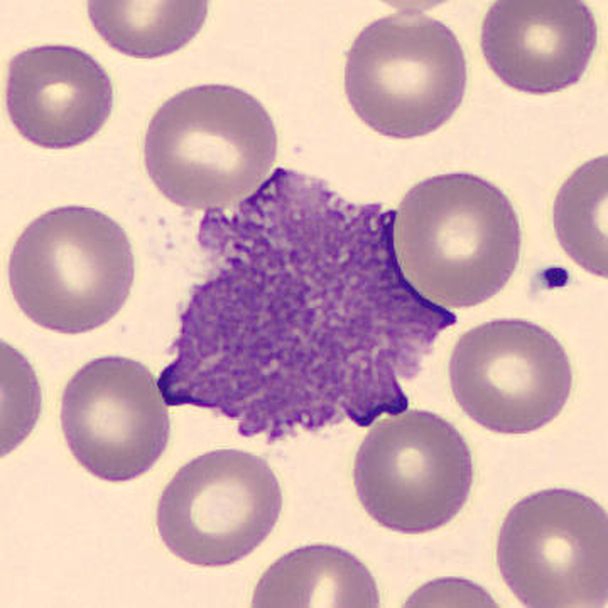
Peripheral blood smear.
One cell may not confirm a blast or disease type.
Classified as a lysed cell.